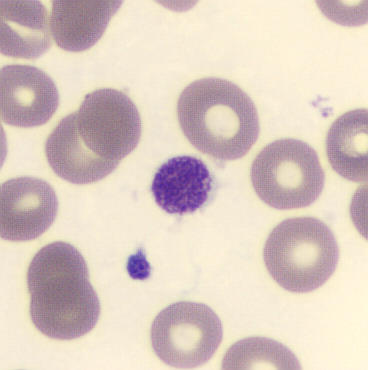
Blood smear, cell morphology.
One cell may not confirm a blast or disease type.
The cell is a giant platelet.